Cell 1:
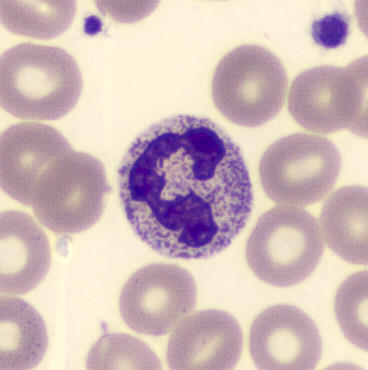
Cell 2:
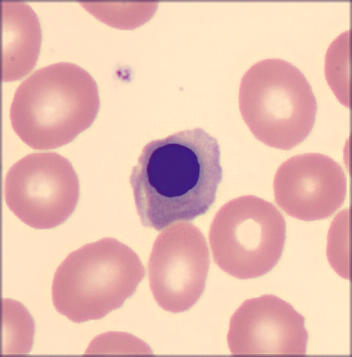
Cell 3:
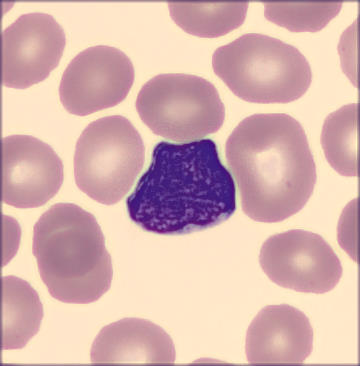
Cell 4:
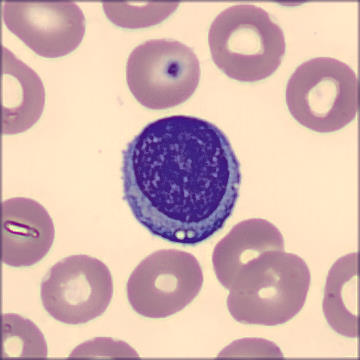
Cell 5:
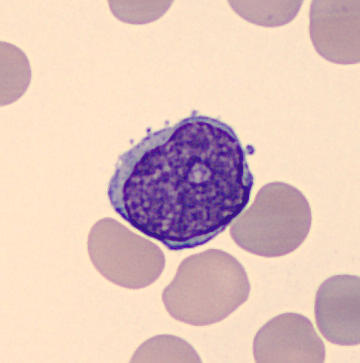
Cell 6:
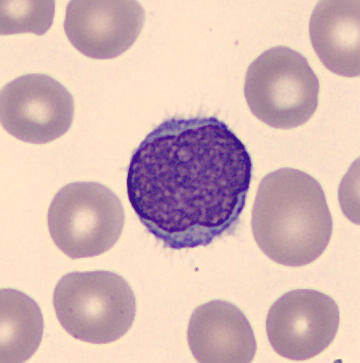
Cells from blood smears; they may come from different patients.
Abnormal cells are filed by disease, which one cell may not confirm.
Cell 1: neutrophil
Cell 2: erythroblast
Cell 3: follicular lymphoma cell
Cell 4: mantle cell lymphoma cell
Cell 5: mantle cell lymphoma cell
Cell 6: mantle cell lymphoma cell